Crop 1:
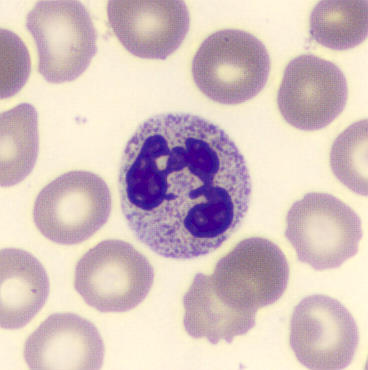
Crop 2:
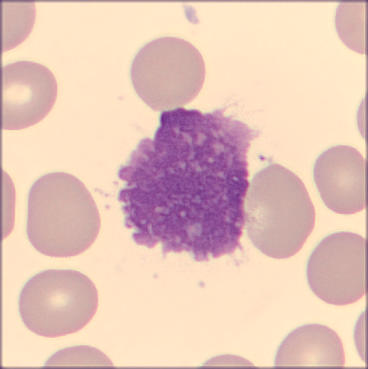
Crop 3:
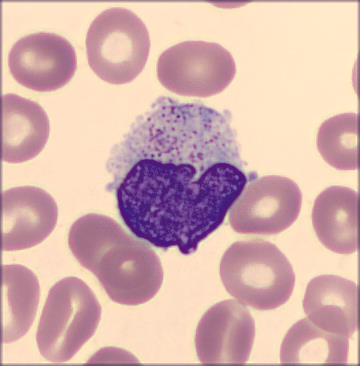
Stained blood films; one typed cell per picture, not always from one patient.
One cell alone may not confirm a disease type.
Crop 1: neutrophil
Crop 2: lysed cell
Crop 3: large granular lymphocyte